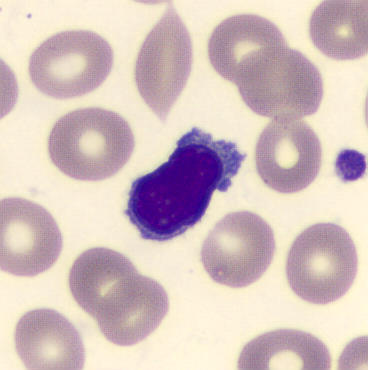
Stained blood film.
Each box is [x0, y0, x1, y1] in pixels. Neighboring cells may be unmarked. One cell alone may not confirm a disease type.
Lymphocyte: [124, 125, 246, 242]